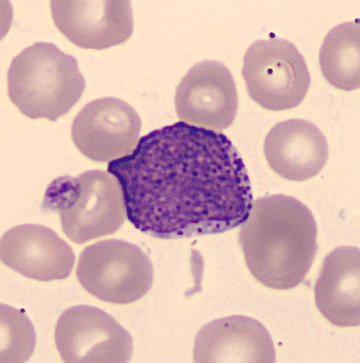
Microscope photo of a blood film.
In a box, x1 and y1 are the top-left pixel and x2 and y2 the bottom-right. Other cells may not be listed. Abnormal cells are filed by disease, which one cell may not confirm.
Myelocyte: x1=108 y1=119 x2=254 y2=239